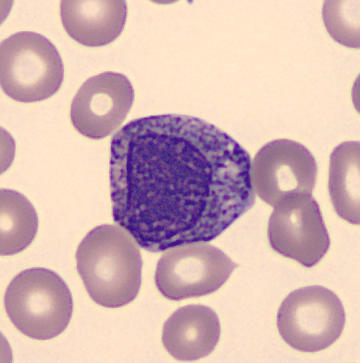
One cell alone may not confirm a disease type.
Microscope photo of a blood film.
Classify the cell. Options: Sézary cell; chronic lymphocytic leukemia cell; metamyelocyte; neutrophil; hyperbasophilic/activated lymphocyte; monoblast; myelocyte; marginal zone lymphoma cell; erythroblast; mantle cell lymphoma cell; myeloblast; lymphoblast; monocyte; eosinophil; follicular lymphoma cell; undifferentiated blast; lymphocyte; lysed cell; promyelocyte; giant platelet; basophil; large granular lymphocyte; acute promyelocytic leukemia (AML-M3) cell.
Myelocyte.